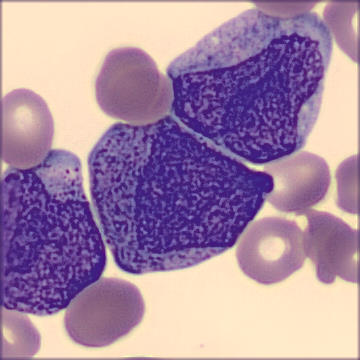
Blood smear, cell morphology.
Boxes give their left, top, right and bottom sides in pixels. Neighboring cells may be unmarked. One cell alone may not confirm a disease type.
Acute promyelocytic leukemia (AML-M3) cell: left=0, top=149, right=106, bottom=308
Acute promyelocytic leukemia (AML-M3) cell: left=85, top=111, right=271, bottom=275
Acute promyelocytic leukemia (AML-M3) cell: left=164, top=6, right=332, bottom=166
3 cells are marked: acute promyelocytic leukemia (AML-M3) cell (3).